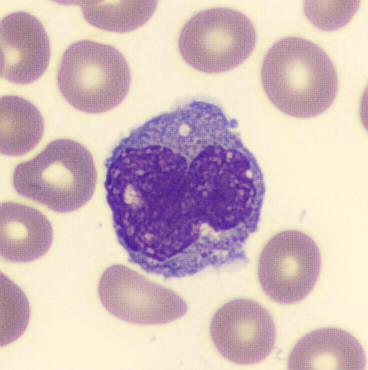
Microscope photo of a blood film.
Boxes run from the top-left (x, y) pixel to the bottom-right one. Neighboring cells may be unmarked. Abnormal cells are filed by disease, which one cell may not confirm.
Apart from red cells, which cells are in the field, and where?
Monocyte: (99, 95) to (271, 280)